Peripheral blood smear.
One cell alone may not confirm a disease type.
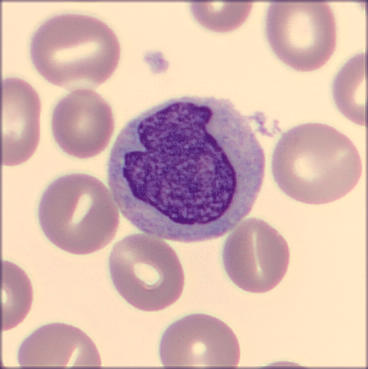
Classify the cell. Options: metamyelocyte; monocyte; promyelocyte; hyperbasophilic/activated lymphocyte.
Monocyte.